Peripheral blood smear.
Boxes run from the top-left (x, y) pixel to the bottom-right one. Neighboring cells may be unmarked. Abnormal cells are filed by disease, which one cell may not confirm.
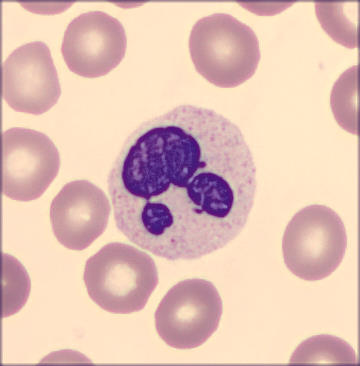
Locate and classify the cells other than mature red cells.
Neutrophil: (107, 104) to (257, 262)